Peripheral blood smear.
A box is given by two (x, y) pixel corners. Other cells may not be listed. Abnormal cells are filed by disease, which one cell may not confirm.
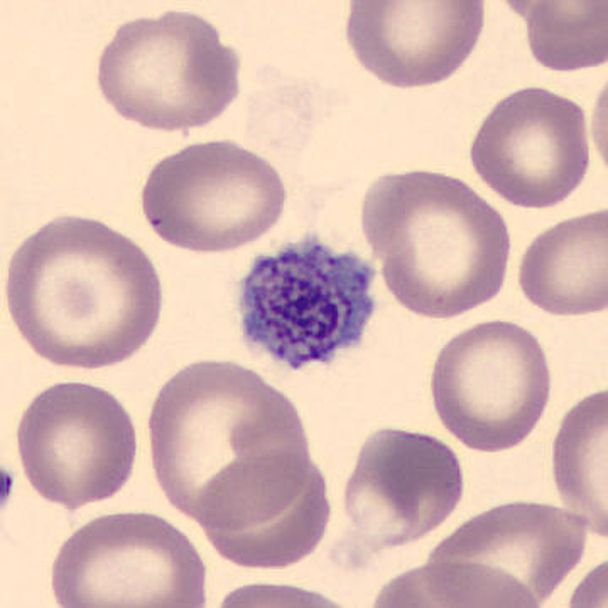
Giant platelet: (235, 242)-(378, 364)